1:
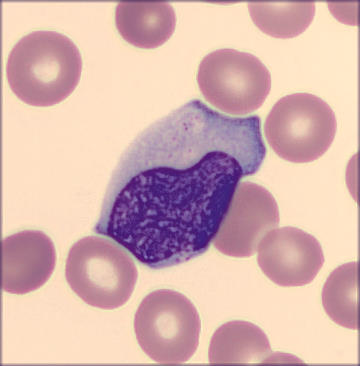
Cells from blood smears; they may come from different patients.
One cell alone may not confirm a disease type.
Hyperbasophilic/activated lymphocyte.
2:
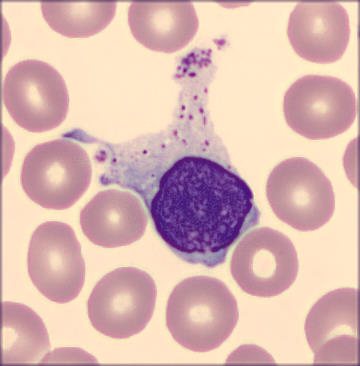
Large granular lymphocyte.
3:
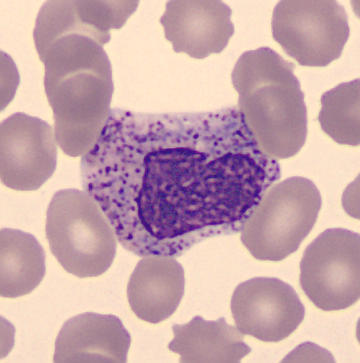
Metamyelocyte.